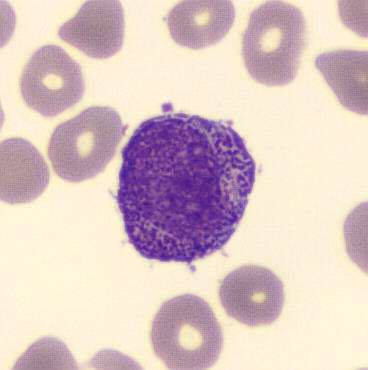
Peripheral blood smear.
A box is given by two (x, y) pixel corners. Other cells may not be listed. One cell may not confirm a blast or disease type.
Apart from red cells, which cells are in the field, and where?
Acute promyelocytic leukemia (AML-M3) cell: (113, 108)-(259, 266)